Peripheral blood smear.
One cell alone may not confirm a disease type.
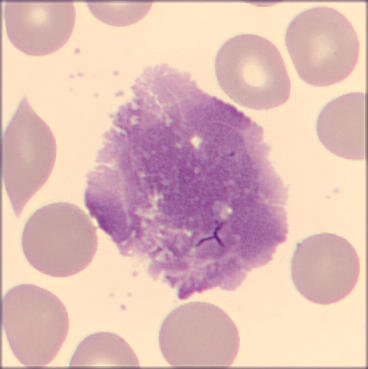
Lysed cell.